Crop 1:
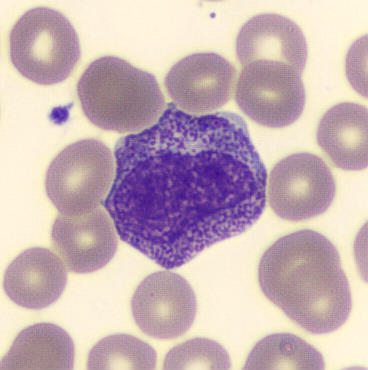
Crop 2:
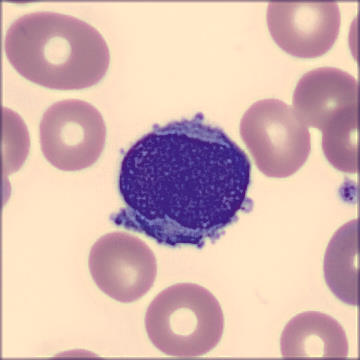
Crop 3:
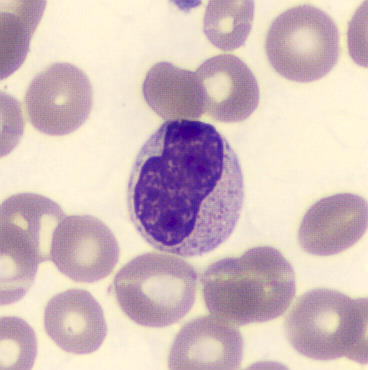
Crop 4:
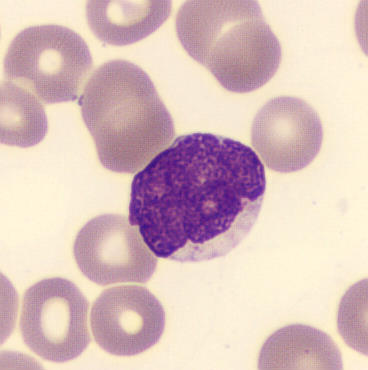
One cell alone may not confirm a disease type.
Cells from blood smears; they may come from different patients.
Crop 1: promyelocyte
Crop 2: acute promyelocytic leukemia (AML-M3) cell
Crop 3: metamyelocyte
Crop 4: myeloblast